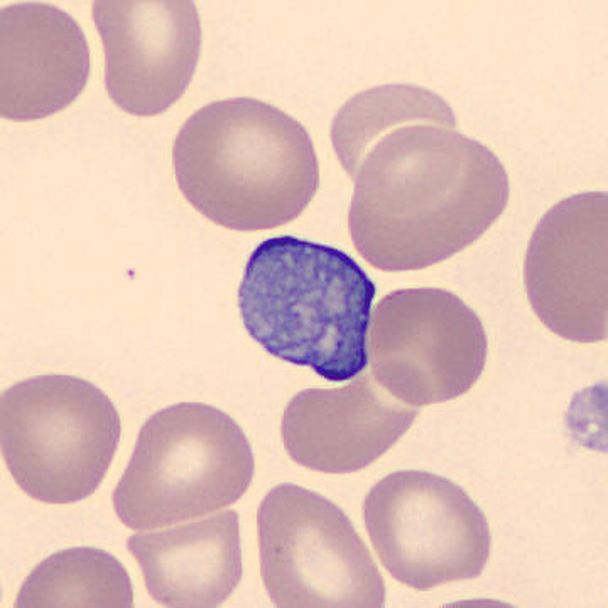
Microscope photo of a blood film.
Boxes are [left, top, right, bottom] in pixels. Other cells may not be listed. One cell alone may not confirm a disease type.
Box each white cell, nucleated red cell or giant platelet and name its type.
Giant platelet: [235, 231, 374, 381]